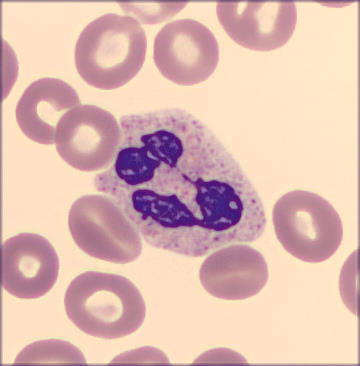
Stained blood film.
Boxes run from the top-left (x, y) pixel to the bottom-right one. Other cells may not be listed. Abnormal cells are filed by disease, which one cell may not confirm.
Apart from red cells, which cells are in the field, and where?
Neutrophil: (97, 106) to (265, 257)